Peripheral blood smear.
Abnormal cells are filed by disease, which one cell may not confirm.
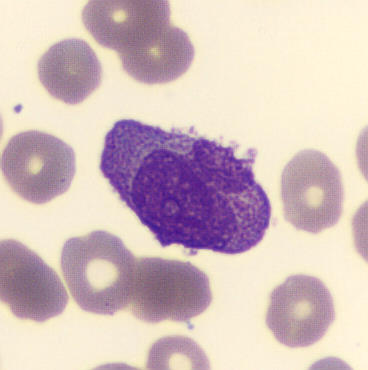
Cell type: acute promyelocytic leukemia (AML-M3) cell.